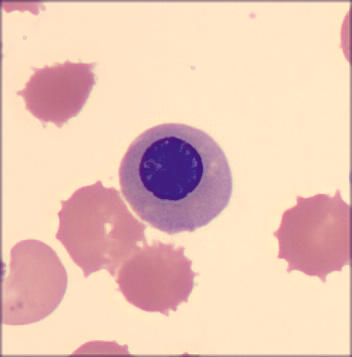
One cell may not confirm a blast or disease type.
Peripheral blood smear.
Erythroblast.